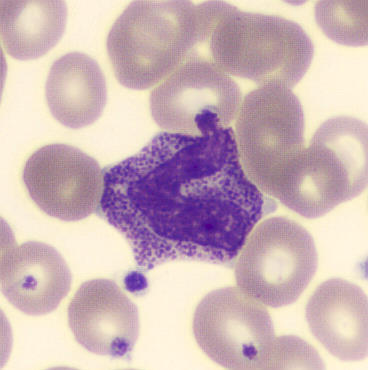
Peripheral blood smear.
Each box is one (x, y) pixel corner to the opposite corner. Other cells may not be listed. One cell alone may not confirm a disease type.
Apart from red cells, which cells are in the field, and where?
Metamyelocyte: (94, 112) to (263, 270)